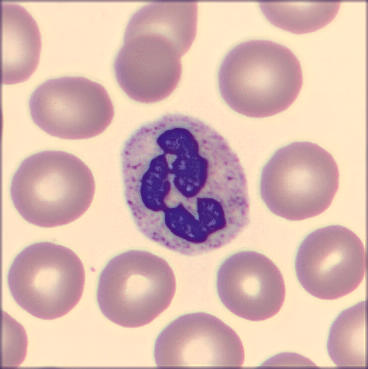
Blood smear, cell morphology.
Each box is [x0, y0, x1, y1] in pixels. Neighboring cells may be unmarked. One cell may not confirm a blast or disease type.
[119, 111, 249, 259]: neutrophil